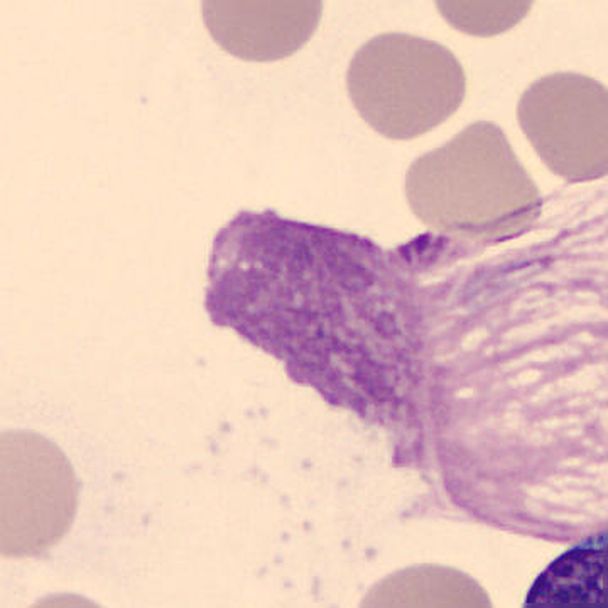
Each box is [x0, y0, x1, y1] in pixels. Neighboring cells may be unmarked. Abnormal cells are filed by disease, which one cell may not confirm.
Peripheral blood smear.
Lysed cell: [210, 203, 604, 546]